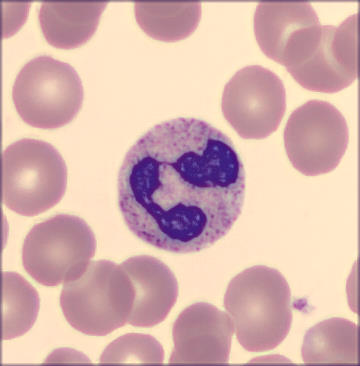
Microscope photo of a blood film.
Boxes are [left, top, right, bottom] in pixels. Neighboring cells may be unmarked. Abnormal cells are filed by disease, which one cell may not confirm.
[116, 116, 248, 256]: neutrophil